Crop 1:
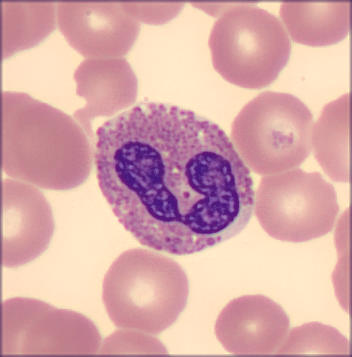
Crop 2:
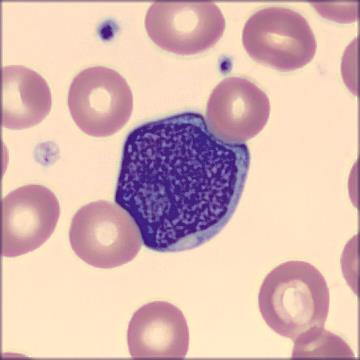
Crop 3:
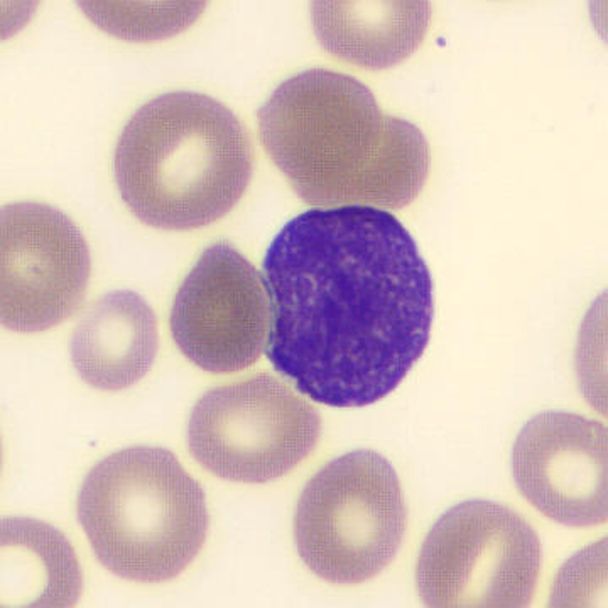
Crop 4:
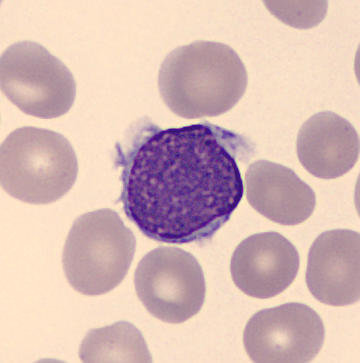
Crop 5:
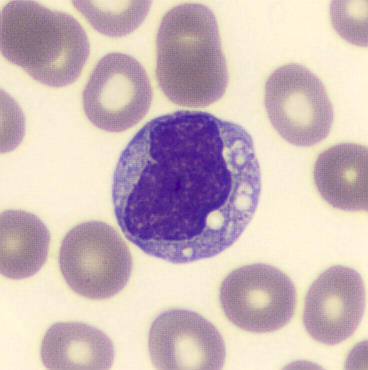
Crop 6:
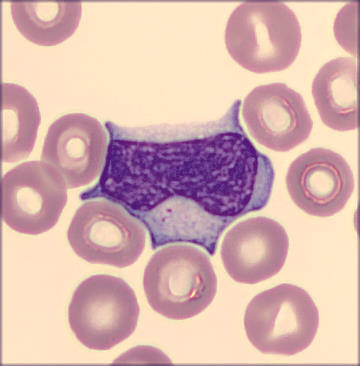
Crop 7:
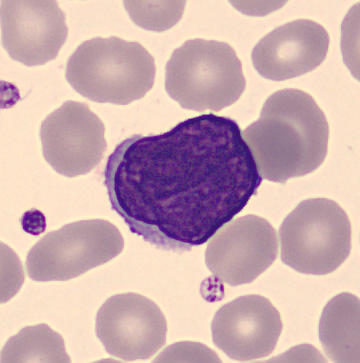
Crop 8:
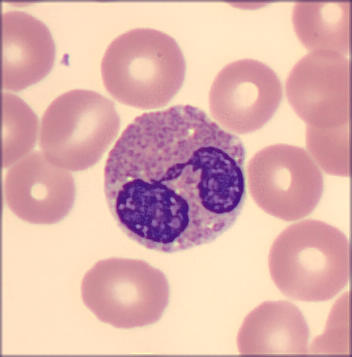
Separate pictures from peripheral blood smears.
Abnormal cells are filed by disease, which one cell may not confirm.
Crop 1: eosinophil
Crop 2: undifferentiated blast
Crop 3: undifferentiated blast
Crop 4: mantle cell lymphoma cell
Crop 5: monocyte
Crop 6: hyperbasophilic/activated lymphocyte
Crop 7: Sézary cell
Crop 8: eosinophil